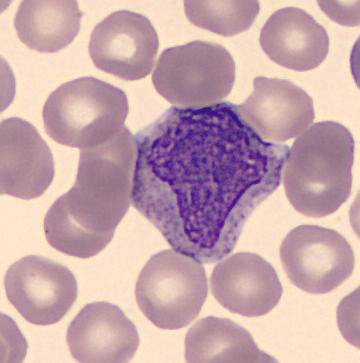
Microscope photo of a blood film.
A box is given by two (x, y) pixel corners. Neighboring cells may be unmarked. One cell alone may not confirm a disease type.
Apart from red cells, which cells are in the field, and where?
Myelocyte: (128, 100)-(286, 264)